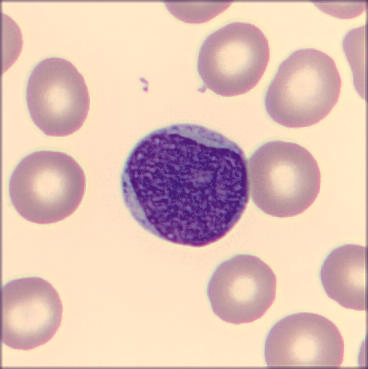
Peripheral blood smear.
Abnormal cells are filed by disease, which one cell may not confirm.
Undifferentiated blast.